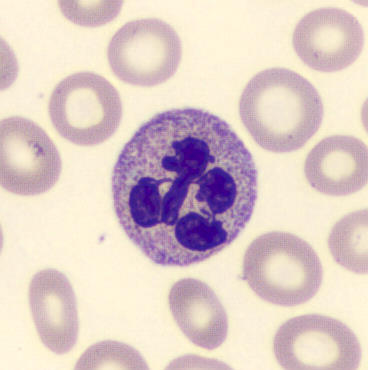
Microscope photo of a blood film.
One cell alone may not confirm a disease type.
Cell type: neutrophil.